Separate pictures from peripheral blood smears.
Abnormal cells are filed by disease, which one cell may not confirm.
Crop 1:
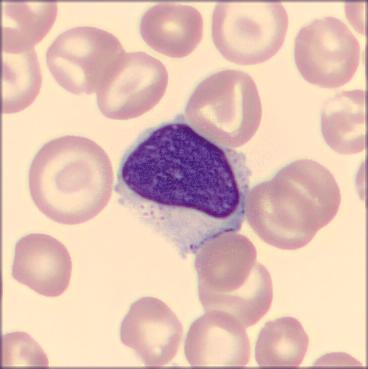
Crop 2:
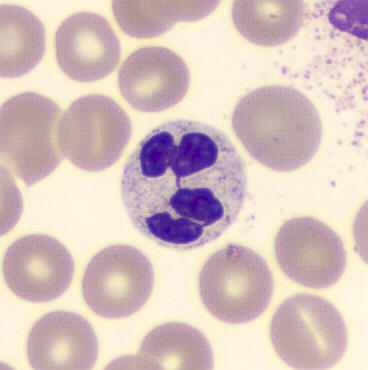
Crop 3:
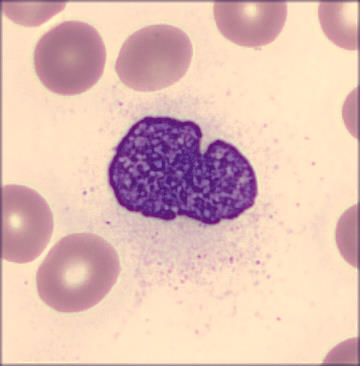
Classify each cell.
Crop 1: large granular lymphocyte
Crop 2: neutrophil
Crop 3: lysed cell